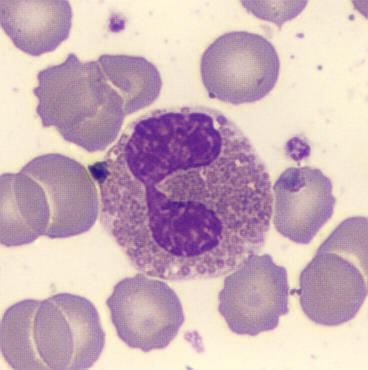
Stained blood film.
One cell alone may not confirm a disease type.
Eosinophil.